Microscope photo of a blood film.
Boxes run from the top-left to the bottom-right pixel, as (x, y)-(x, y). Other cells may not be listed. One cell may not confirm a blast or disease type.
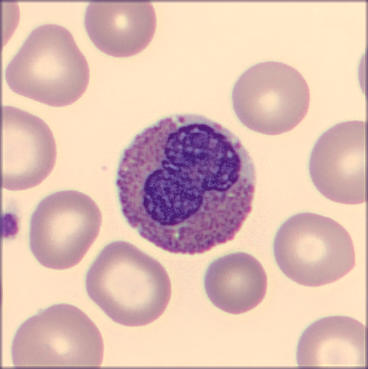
(114, 110)-(256, 256): eosinophil